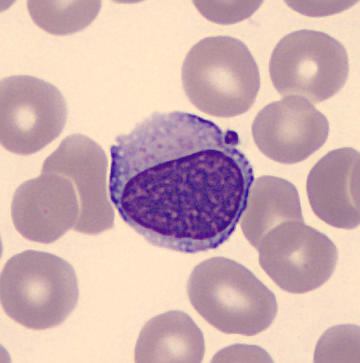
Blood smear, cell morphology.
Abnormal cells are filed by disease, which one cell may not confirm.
Large granular lymphocyte.